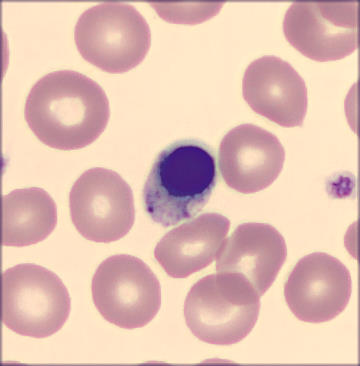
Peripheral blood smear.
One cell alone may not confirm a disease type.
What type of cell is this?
Erythroblast.